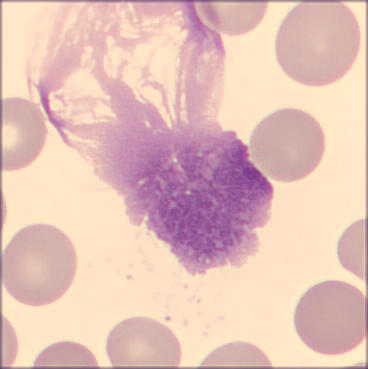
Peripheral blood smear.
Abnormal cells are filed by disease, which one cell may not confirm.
This is a lysed cell.